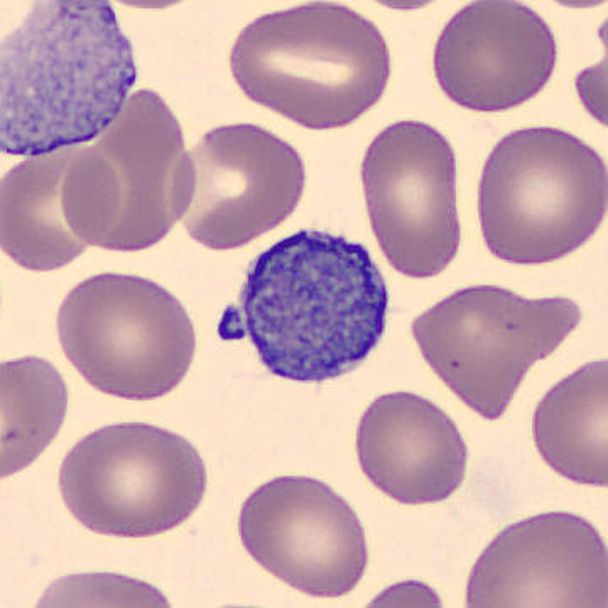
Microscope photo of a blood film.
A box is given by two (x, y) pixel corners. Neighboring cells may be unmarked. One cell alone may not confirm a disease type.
(239, 225)-(390, 383): giant platelet